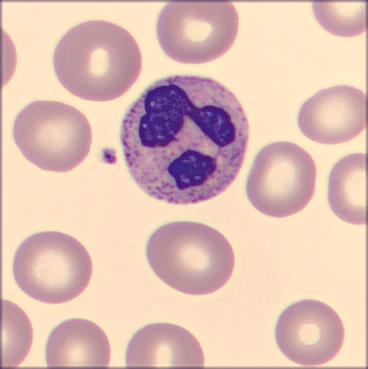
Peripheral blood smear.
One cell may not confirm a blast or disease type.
Classified as a neutrophil.